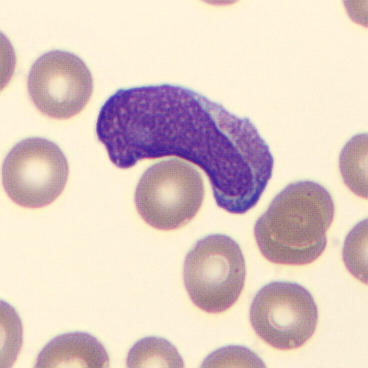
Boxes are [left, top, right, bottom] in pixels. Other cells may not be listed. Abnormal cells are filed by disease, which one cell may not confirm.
Blood smear, cell morphology.
Myeloblast: [85, 59, 281, 224]